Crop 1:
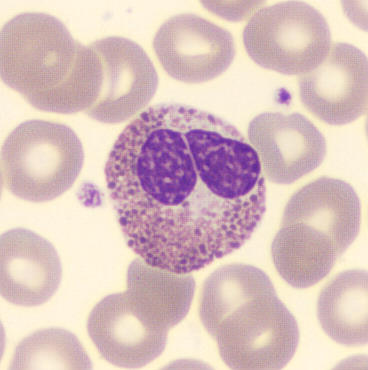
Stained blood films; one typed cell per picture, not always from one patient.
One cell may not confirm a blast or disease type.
Eosinophil.
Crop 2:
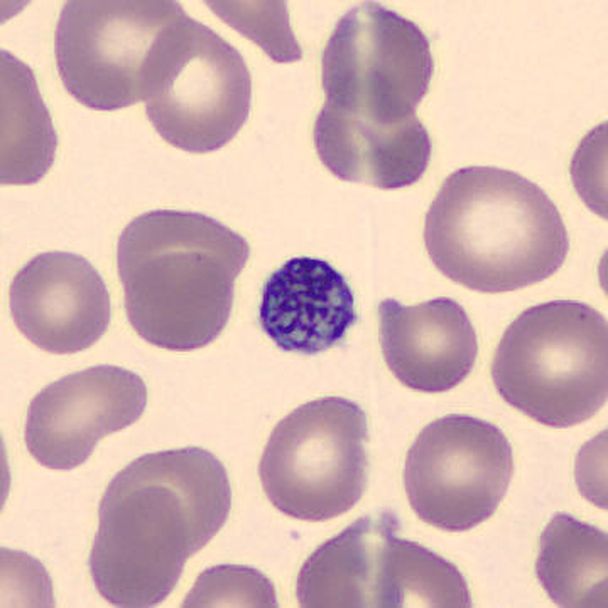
Giant platelet.
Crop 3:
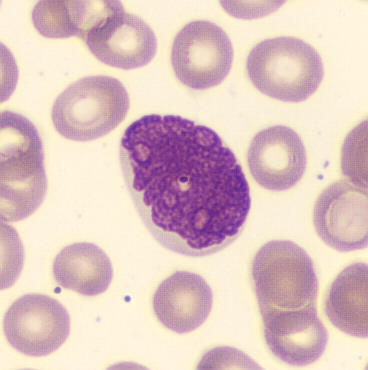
Lymphoblast.